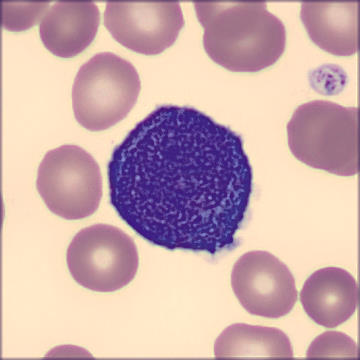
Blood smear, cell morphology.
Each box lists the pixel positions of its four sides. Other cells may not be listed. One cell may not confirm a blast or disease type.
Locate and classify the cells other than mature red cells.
Acute promyelocytic leukemia (AML-M3) cell: left=106, top=103, right=255, bottom=259